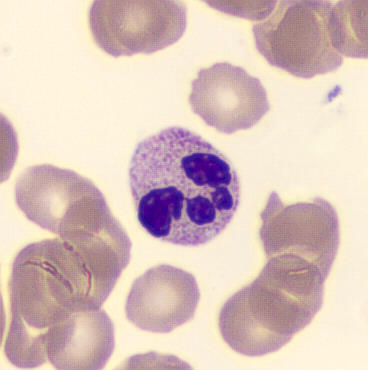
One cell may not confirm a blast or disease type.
Peripheral blood smear.
Neutrophil.